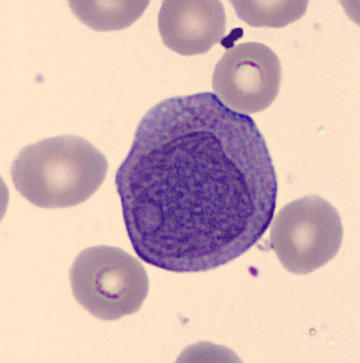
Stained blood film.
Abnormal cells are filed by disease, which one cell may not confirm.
Cell type: acute promyelocytic leukemia (AML-M3) cell.